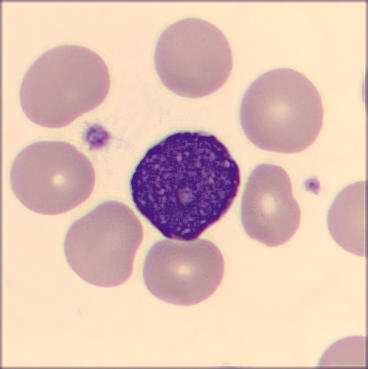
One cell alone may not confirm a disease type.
Blood smear, cell morphology.
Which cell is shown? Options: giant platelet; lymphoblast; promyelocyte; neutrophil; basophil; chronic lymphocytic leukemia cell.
This is a lymphoblast.